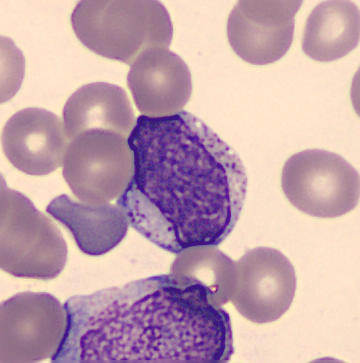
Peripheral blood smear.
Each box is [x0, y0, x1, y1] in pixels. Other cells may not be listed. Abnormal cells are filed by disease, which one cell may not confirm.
[122, 106, 249, 253]: myelocyte